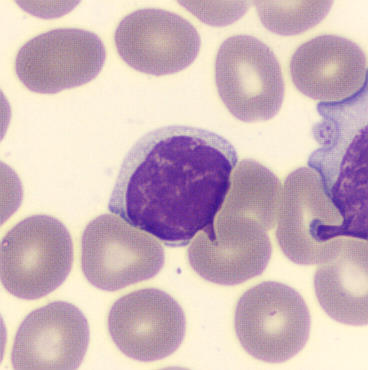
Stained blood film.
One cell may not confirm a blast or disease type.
Cell type: chronic lymphocytic leukemia cell.